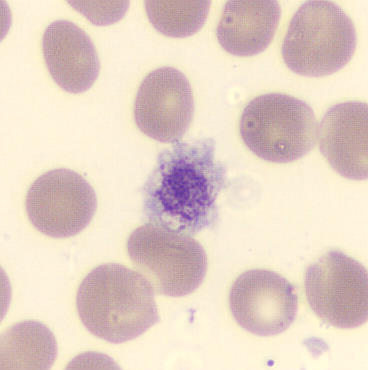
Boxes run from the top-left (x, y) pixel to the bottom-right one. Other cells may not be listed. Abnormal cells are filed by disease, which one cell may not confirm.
Blood smear, cell morphology.
Giant platelet: (139, 136) to (229, 239)